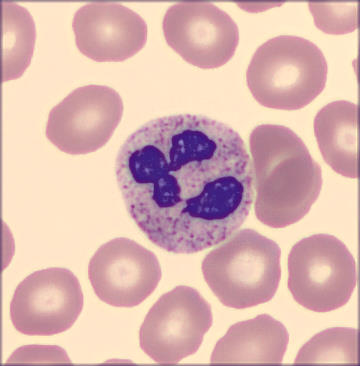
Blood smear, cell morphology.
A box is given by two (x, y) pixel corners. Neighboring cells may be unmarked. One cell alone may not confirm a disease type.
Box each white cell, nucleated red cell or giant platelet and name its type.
Neutrophil: (113, 110)-(254, 257)